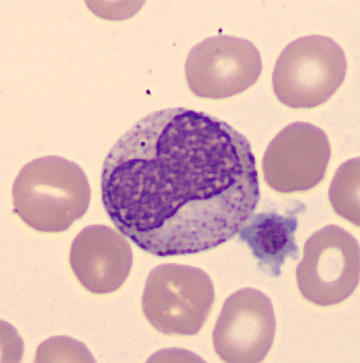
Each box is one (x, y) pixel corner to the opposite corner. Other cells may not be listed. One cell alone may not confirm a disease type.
Stained blood film.
Metamyelocyte: (100, 103) to (258, 256)